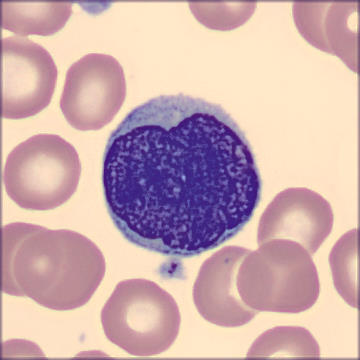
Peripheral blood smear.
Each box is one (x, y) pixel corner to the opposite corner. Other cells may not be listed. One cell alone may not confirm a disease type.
(100, 91) to (262, 257): Sézary cell